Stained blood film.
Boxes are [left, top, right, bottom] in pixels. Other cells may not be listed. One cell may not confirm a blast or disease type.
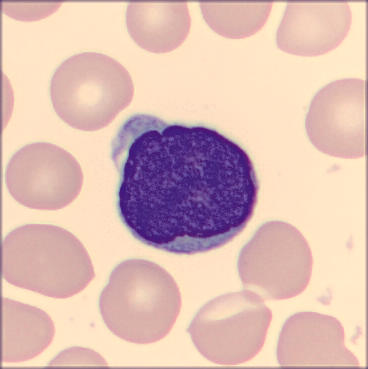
Sézary cell: [111, 109, 258, 257]